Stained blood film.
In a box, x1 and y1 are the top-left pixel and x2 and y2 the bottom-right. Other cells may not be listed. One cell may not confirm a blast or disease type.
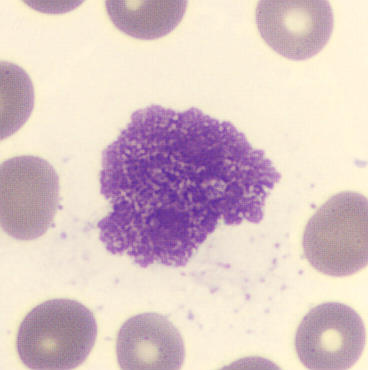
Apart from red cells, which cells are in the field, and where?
Lysed cell: x1=96 y1=102 x2=280 y2=270